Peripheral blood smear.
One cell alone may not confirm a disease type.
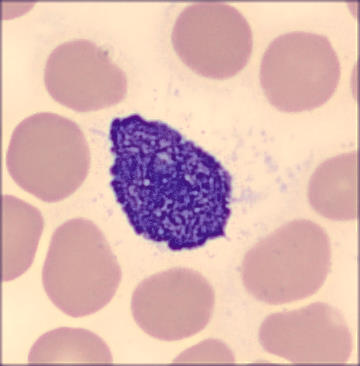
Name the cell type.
This is a lysed cell.